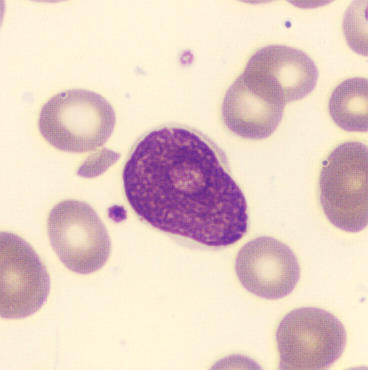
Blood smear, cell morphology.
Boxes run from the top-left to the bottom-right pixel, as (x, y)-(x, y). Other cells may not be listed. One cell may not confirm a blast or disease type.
Lymphoblast: (121, 122)-(251, 253)